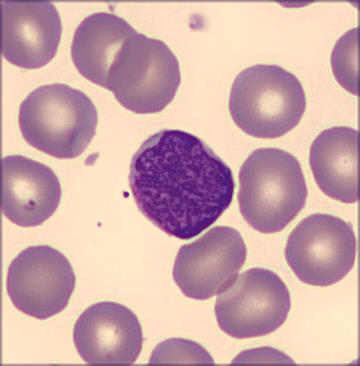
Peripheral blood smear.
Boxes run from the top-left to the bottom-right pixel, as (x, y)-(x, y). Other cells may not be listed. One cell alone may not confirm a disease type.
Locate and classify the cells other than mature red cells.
Follicular lymphoma cell: (127, 126)-(235, 239)